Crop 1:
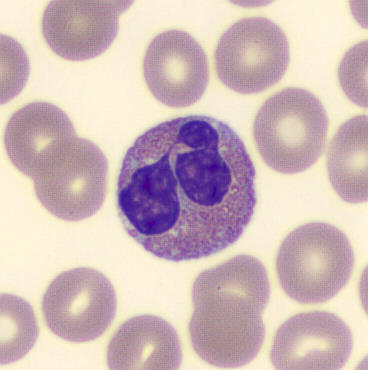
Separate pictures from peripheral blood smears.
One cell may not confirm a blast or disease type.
Eosinophil.
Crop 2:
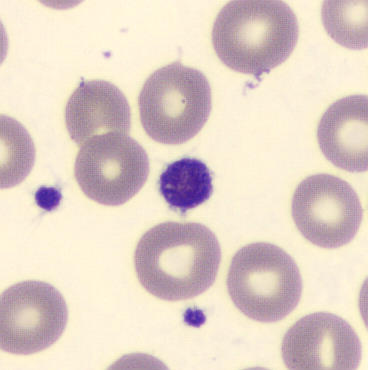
Giant platelet.
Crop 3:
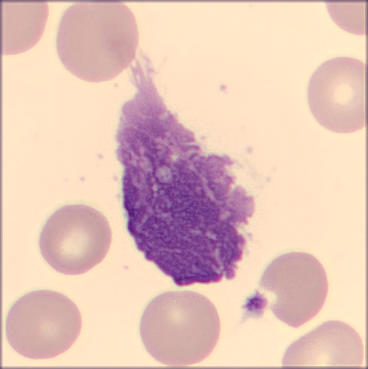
Lysed cell.